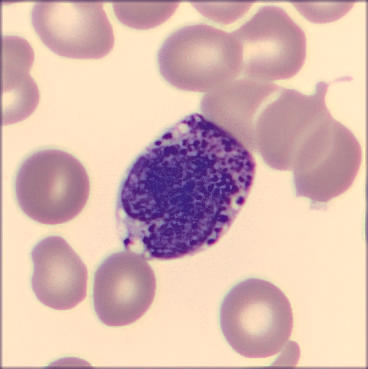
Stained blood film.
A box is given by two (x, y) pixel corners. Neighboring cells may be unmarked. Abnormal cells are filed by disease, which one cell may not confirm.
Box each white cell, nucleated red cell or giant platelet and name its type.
Basophil: (113, 113)-(256, 261)